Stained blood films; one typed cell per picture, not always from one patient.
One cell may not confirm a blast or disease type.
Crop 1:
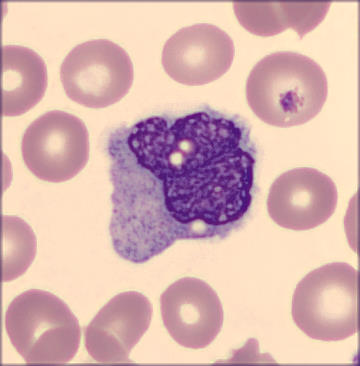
Monocyte.
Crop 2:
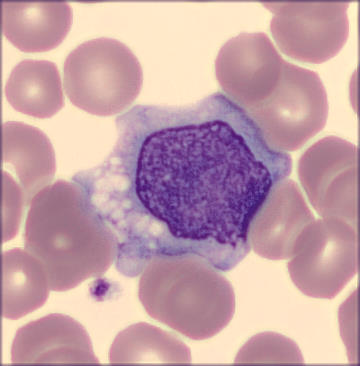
Monocyte.
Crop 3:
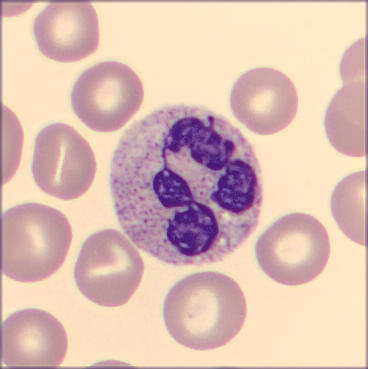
Neutrophil.
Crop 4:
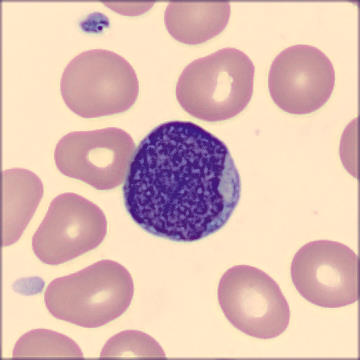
Undifferentiated blast.